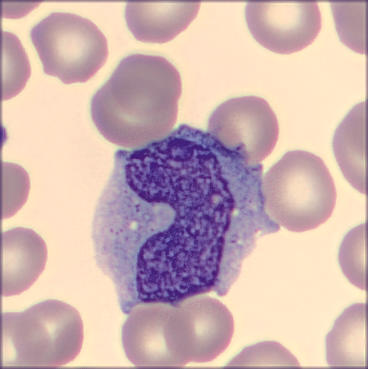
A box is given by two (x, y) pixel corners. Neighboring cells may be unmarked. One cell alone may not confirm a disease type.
Microscope photo of a blood film.
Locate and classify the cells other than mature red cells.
Monocyte: (92, 121)-(267, 314)